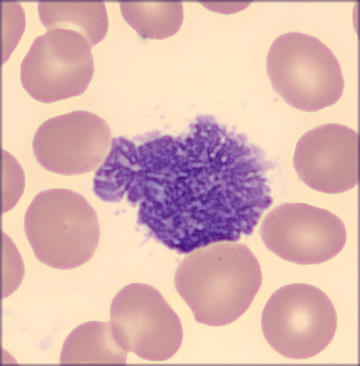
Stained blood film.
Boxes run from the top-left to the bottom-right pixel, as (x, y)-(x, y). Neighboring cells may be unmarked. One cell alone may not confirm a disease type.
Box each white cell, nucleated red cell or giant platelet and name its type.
Lysed cell: (91, 113)-(272, 257)